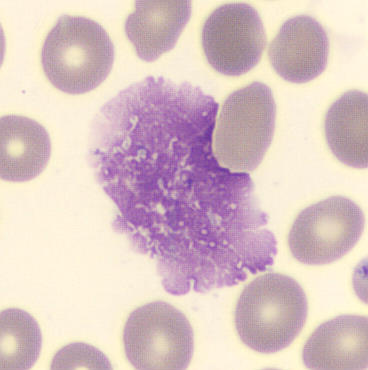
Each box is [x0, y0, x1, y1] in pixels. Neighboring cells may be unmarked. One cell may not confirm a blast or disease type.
Peripheral blood smear.
Lysed cell: [85, 70, 272, 299]